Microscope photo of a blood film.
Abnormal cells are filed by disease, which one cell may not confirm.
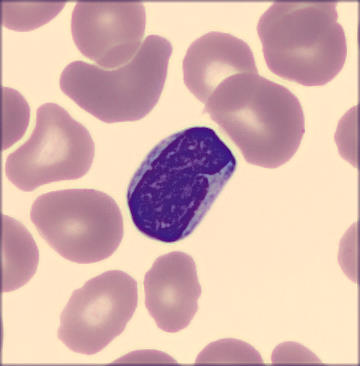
This is a follicular lymphoma cell.